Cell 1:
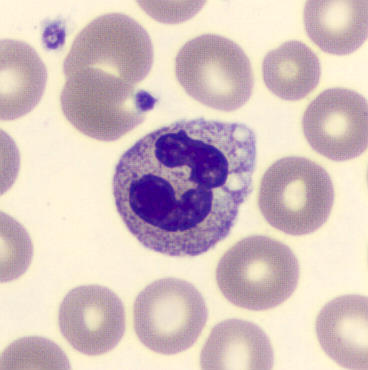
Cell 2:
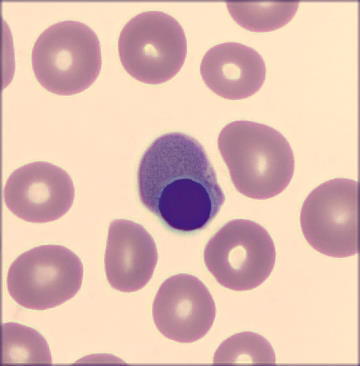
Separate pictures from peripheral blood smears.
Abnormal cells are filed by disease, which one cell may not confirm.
Cell 1: neutrophil
Cell 2: erythroblast